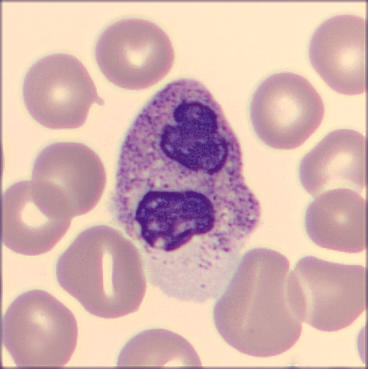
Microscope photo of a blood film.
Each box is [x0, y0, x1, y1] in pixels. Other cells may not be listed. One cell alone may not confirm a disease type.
Neutrophil: [109, 76, 259, 306]